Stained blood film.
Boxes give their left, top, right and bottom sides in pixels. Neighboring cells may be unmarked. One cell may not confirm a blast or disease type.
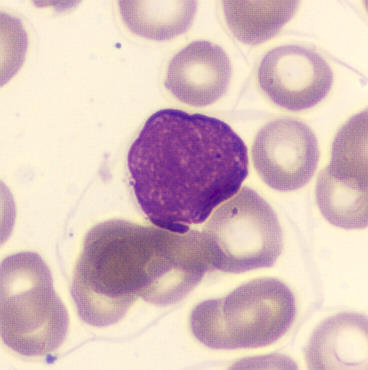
Lymphoblast: left=125, top=107, right=249, bottom=231